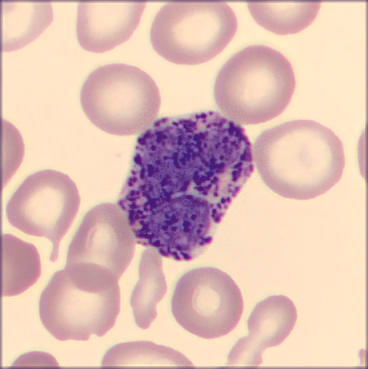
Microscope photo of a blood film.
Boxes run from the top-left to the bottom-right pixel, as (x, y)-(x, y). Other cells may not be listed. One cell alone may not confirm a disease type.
Basophil: (116, 108)-(256, 262)